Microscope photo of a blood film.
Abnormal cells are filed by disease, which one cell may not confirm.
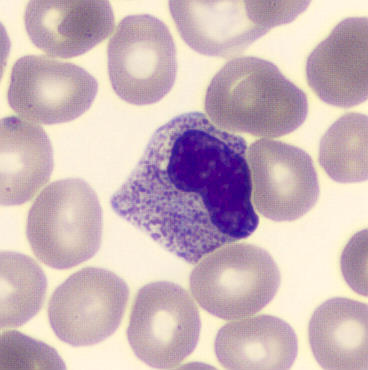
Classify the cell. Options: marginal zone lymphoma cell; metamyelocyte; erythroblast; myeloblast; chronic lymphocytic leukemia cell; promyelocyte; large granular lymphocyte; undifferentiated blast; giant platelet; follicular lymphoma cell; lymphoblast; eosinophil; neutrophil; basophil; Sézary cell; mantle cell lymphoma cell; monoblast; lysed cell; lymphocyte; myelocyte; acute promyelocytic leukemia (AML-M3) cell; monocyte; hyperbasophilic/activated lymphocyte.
The cell is a neutrophil.